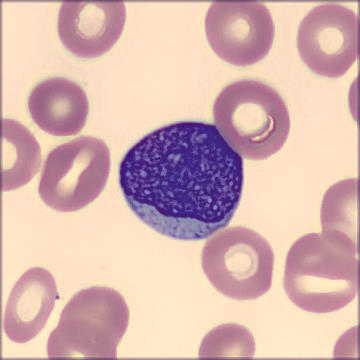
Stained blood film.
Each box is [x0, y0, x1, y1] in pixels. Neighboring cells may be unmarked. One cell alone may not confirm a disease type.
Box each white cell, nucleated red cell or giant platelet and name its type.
Undifferentiated blast: [117, 117, 247, 243]